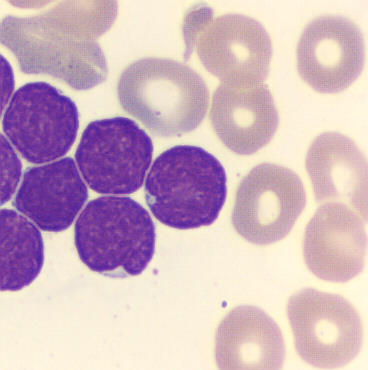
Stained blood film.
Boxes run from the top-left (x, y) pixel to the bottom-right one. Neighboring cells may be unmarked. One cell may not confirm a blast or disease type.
Follicular lymphoma cell: (1, 81) to (79, 164)
Follicular lymphoma cell: (14, 155) to (87, 232)
Follicular lymphoma cell: (72, 194) to (160, 280)
Follicular lymphoma cell: (76, 116) to (152, 195)
Follicular lymphoma cell: (155, 123) to (235, 230)
5 cells are marked: follicular lymphoma cell (5).